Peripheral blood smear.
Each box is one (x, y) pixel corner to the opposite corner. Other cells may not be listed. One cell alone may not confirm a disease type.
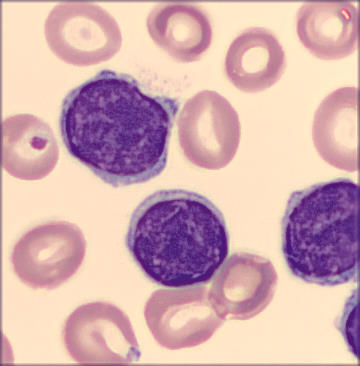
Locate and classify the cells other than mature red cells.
3 cells are marked: chronic lymphocytic leukemia cell (3).
Chronic lymphocytic leukemia cell: (57, 67) to (176, 188)
Chronic lymphocytic leukemia cell: (123, 188) to (230, 287)
Chronic lymphocytic leukemia cell: (276, 176) to (359, 287)